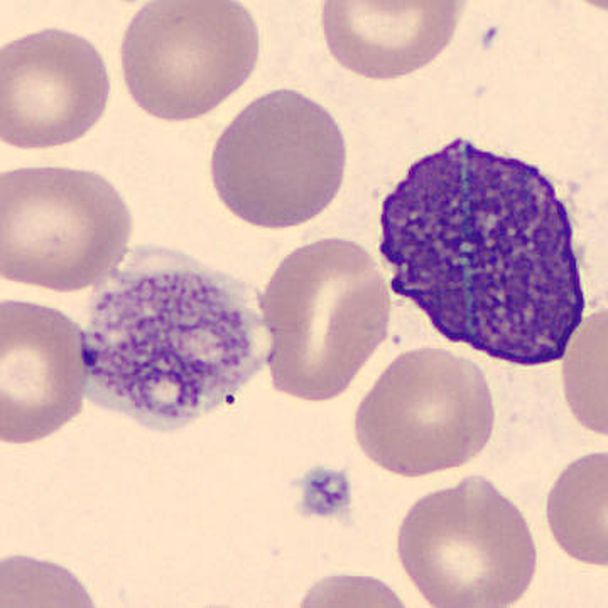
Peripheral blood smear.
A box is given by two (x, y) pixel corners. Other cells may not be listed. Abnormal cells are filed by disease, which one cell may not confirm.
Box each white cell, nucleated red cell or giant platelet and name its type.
Giant platelet: (82, 242)-(260, 433)
Lysed cell: (336, 142)-(584, 406)